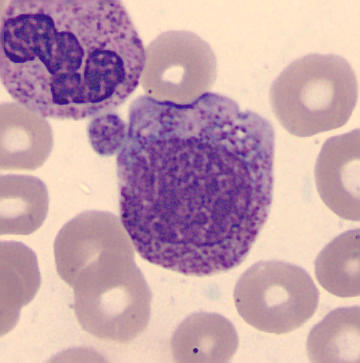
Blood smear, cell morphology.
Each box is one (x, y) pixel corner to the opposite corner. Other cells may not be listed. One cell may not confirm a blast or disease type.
Promyelocyte: (113, 88) to (275, 277)